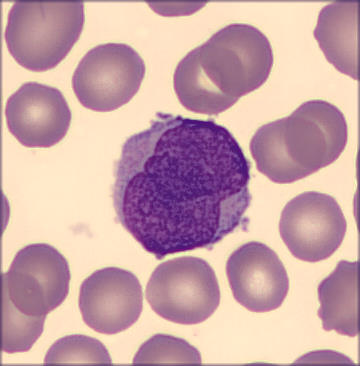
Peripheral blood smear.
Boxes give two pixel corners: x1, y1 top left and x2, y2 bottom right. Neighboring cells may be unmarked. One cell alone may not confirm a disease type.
Acute promyelocytic leukemia (AML-M3) cell: x1=110 y1=112 x2=253 y2=260